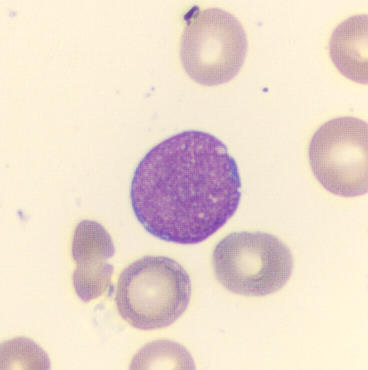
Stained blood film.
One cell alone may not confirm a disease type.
Lymphoblast.